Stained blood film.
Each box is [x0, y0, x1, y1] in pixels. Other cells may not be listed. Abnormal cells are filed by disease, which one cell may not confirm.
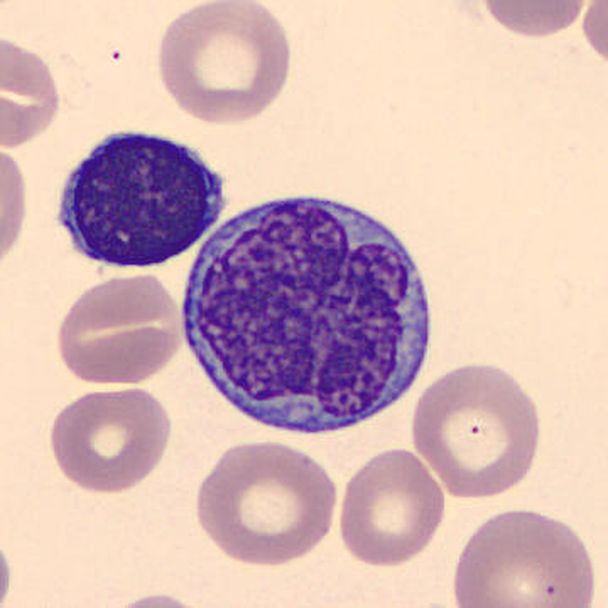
[51, 120, 199, 248]: lymphocyte
[179, 193, 434, 436]: monoblast